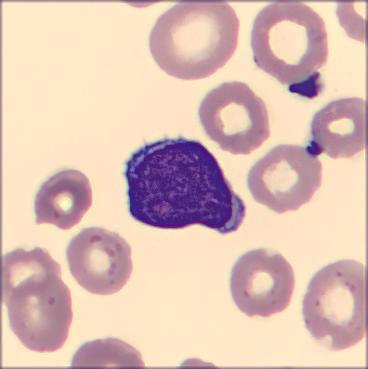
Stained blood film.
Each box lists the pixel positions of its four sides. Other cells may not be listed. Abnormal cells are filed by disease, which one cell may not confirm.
Lymphocyte: left=122, top=133, right=242, bottom=233